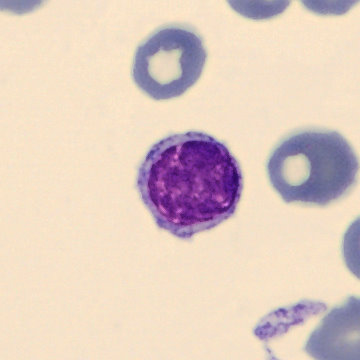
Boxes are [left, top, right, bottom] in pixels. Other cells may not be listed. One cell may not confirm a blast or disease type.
Blood smear, cell morphology.
Chronic lymphocytic leukemia cell: [0, 0, 63, 16]
Chronic lymphocytic leukemia cell: [134, 127, 245, 241]